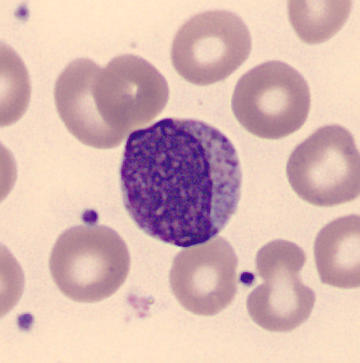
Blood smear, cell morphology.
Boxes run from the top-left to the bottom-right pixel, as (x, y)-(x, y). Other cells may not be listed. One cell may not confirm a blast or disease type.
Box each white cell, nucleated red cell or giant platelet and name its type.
Myelocyte: (117, 117)-(243, 247)